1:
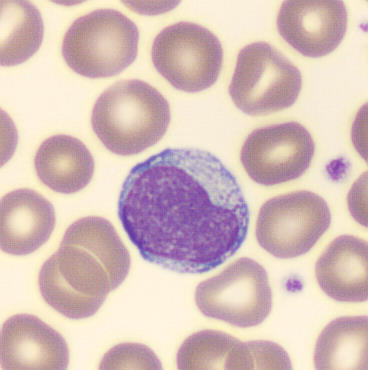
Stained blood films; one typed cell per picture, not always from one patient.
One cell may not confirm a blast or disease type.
Large granular lymphocyte.
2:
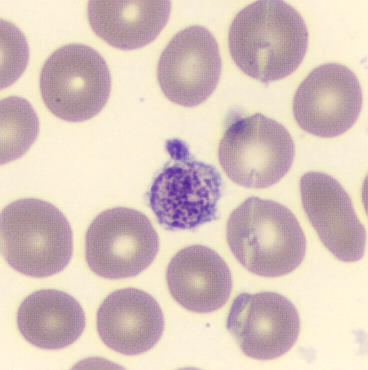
Giant platelet.
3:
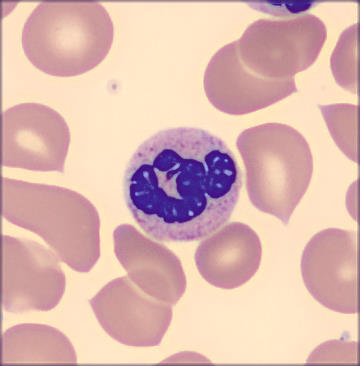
Neutrophil.